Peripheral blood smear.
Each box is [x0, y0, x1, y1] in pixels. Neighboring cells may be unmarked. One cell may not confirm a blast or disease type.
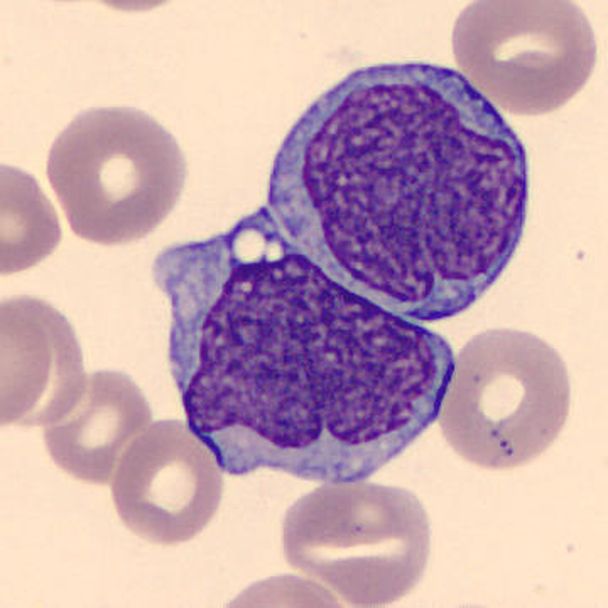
Monoblast: [154, 208, 447, 482]
Monoblast: [270, 61, 532, 317]